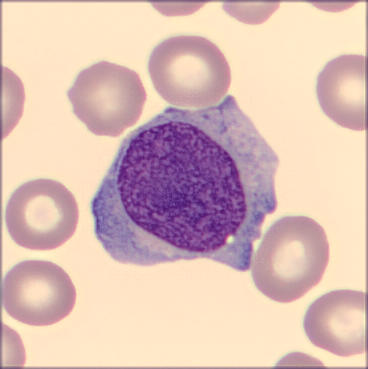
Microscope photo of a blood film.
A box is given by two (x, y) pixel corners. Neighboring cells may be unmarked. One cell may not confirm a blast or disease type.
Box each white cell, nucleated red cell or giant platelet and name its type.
Myeloblast: (89, 100)-(277, 275)